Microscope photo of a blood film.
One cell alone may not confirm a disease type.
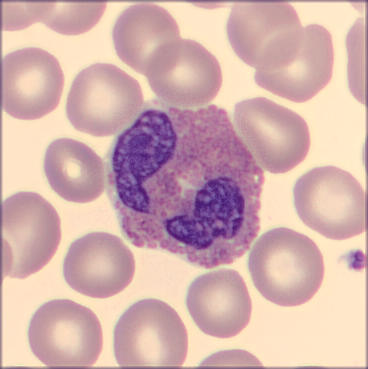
Eosinophil.